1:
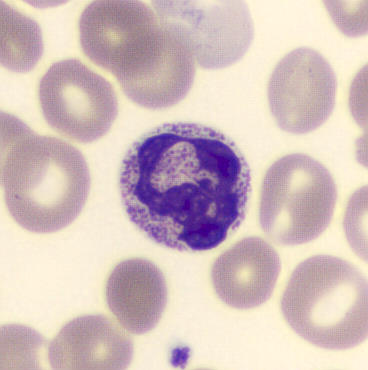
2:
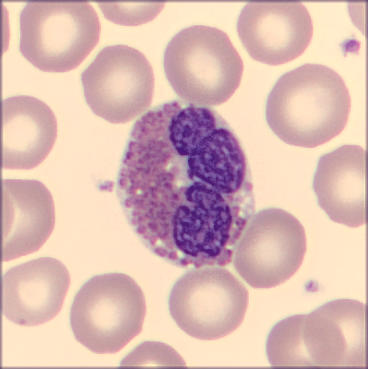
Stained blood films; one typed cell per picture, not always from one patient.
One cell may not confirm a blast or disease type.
1: neutrophil
2: eosinophil